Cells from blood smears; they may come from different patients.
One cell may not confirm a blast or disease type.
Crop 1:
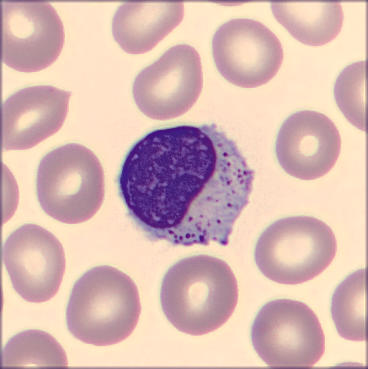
Large granular lymphocyte.
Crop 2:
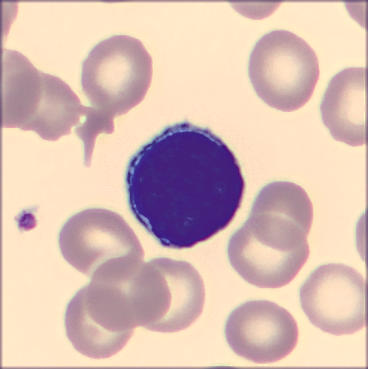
Sézary cell.